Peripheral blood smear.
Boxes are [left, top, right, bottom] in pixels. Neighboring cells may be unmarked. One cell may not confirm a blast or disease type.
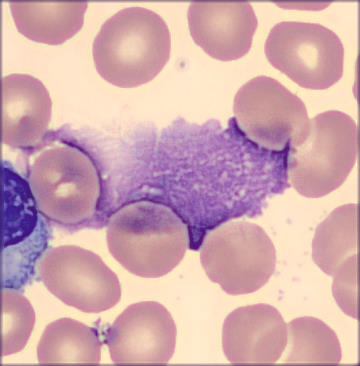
[123, 115, 289, 248]: lysed cell